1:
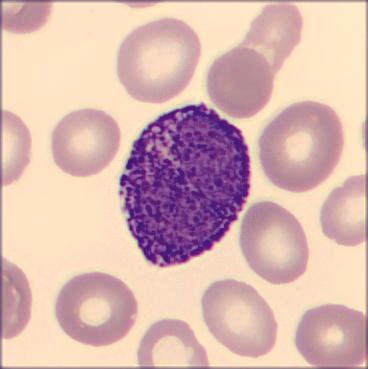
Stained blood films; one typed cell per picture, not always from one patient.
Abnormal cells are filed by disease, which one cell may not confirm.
Basophil.
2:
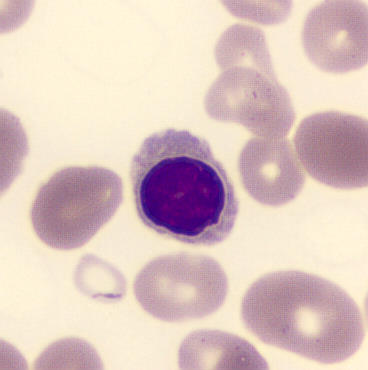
Erythroblast.
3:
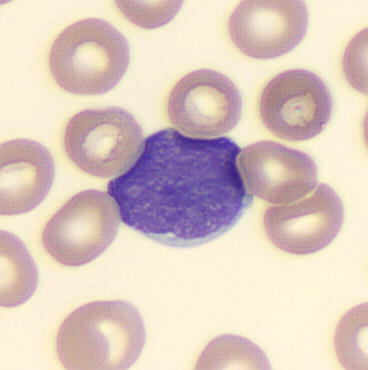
Undifferentiated blast.
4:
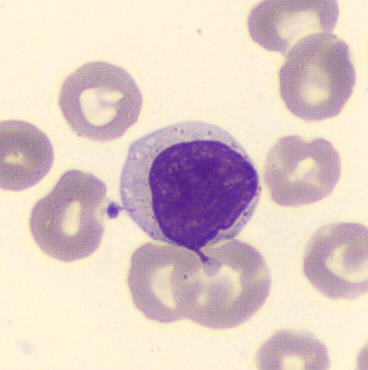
Lymphocyte.